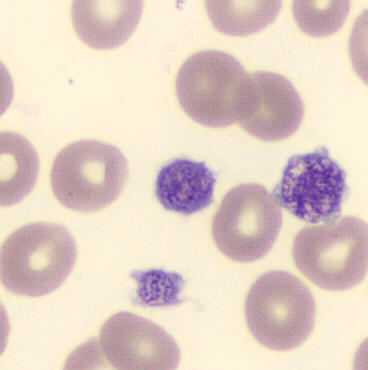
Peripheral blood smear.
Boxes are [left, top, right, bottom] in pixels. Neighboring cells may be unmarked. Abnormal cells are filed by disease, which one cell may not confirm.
Giant platelet: [152, 154, 217, 216]
Giant platelet: [273, 148, 351, 223]